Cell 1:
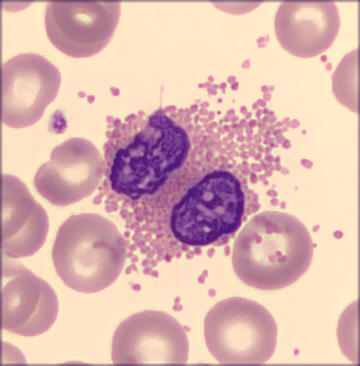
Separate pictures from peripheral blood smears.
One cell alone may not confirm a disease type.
Lysed cell.
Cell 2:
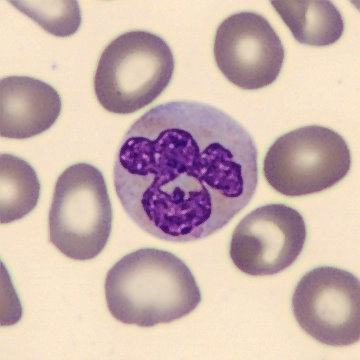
Neutrophil.
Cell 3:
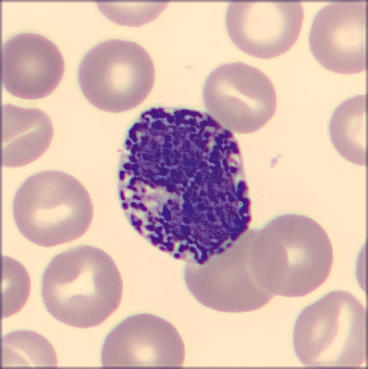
Basophil.
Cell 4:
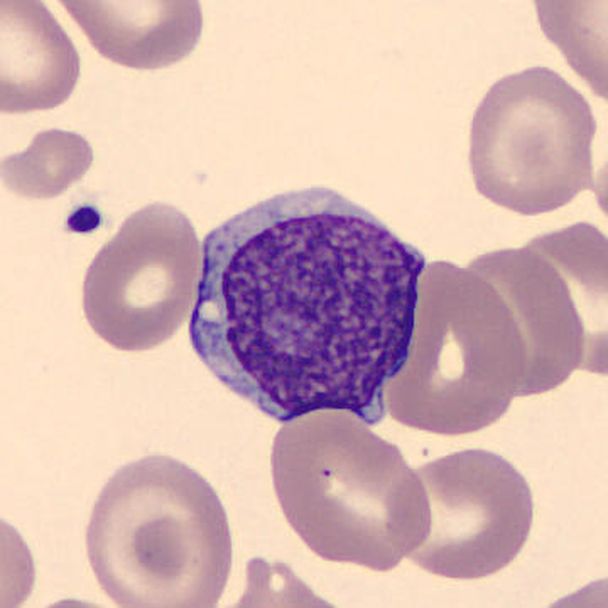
Myeloblast.
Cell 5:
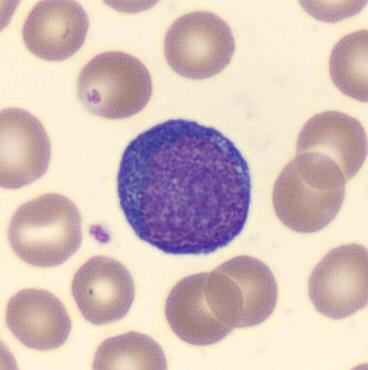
Hyperbasophilic/activated lymphocyte.
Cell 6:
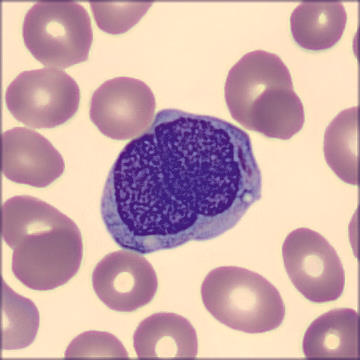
Acute promyelocytic leukemia (AML-M3) cell.